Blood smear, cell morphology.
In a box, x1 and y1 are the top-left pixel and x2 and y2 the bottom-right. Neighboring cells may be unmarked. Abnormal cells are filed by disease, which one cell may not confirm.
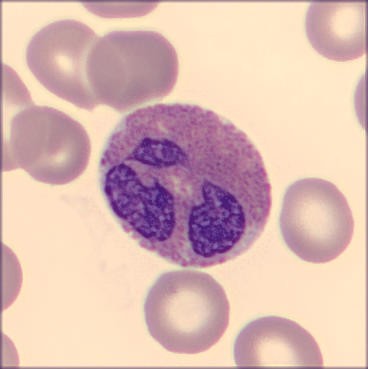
x1=95 y1=101 x2=273 y2=270: eosinophil